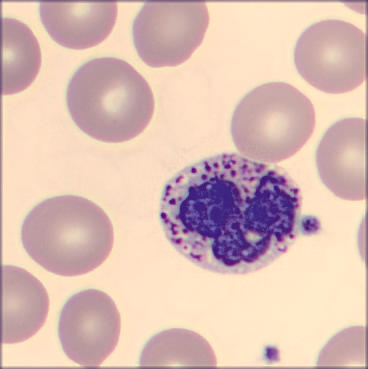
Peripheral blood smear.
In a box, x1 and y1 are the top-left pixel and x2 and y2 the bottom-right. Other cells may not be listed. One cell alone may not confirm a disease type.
x1=156 y1=150 x2=300 y2=278: basophil